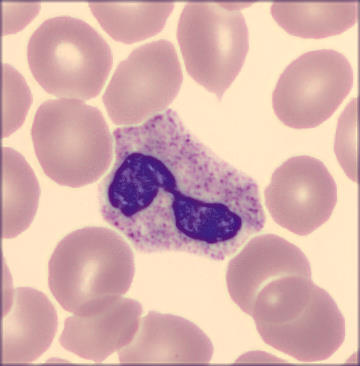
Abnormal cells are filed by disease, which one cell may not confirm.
Peripheral blood smear.
Neutrophil.